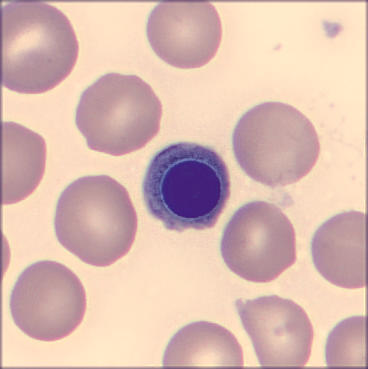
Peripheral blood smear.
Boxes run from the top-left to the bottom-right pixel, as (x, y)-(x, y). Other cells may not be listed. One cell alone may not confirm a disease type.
Erythroblast: (140, 139)-(232, 233)